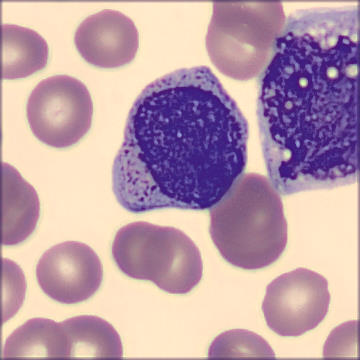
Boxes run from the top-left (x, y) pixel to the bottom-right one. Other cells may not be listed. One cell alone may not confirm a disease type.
Blood smear, cell morphology.
Acute promyelocytic leukemia (AML-M3) cell: (112, 63) to (251, 215)
Acute promyelocytic leukemia (AML-M3) cell: (259, 5) to (351, 190)